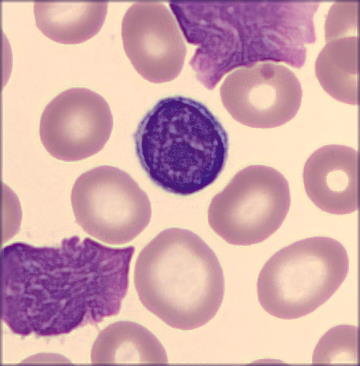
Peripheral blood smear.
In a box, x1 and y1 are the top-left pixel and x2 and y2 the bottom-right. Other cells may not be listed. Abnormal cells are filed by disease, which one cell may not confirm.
3 cells are marked: chronic lymphocytic leukemia cell (2) and lysed cell (1).
Chronic lymphocytic leukemia cell: x1=0 y1=223 x2=135 y2=337
Chronic lymphocytic leukemia cell: x1=132 y1=94 x2=229 y2=195
Lysed cell: x1=137 y1=0 x2=329 y2=88